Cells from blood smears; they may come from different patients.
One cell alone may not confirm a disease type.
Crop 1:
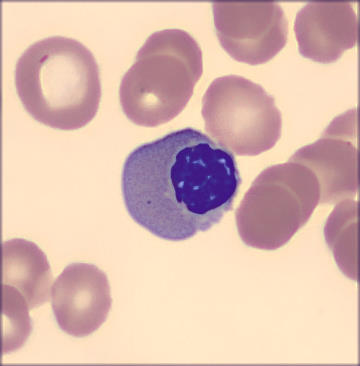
Erythroblast.
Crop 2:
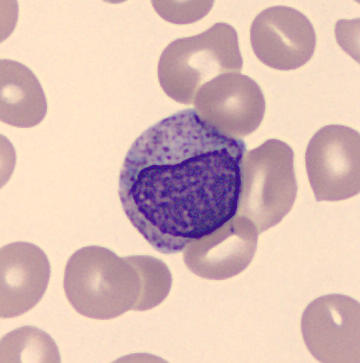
Myelocyte.
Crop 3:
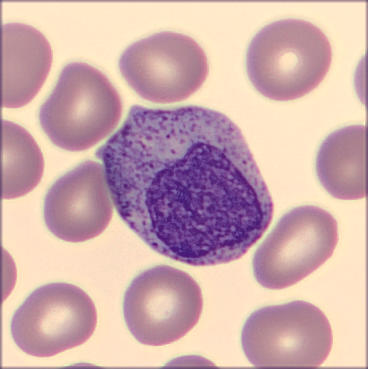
Myelocyte.